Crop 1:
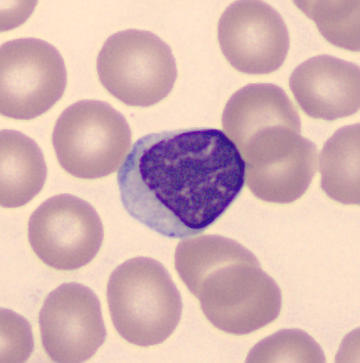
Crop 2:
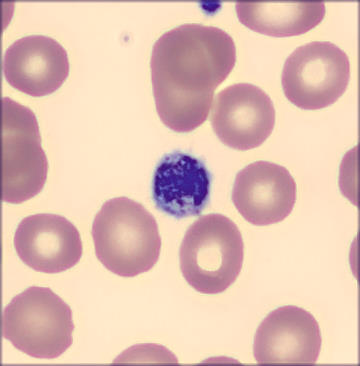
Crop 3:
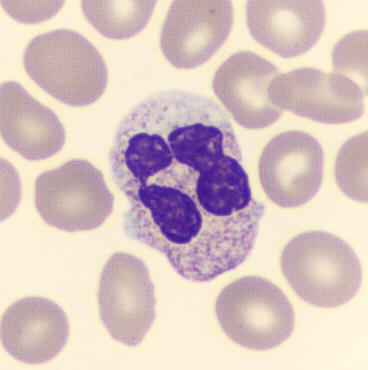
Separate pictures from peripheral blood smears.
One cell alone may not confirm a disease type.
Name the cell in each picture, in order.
Crop 1: chronic lymphocytic leukemia cell
Crop 2: giant platelet
Crop 3: neutrophil